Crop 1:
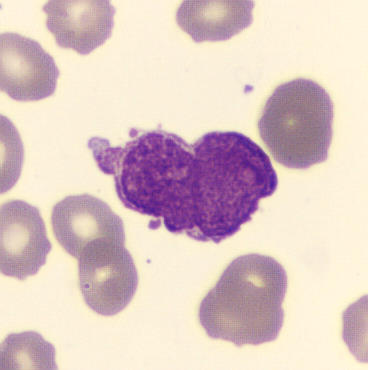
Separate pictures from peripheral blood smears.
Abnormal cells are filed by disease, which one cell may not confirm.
Acute promyelocytic leukemia (AML-M3) cell.
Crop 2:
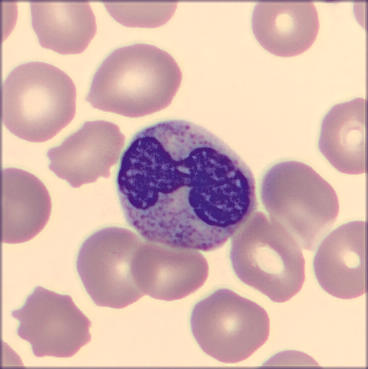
Neutrophil.